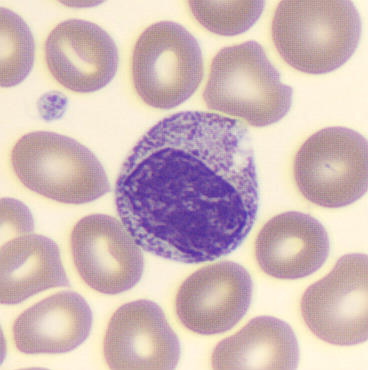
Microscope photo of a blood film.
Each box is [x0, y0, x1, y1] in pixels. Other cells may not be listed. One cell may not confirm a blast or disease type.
Myelocyte: [112, 107, 263, 266]